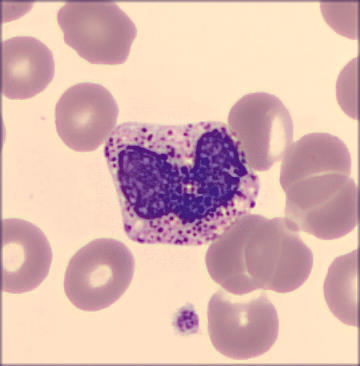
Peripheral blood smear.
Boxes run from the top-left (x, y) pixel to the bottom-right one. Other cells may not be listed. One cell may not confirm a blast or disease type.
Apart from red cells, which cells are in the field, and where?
Basophil: (102, 118) to (257, 248)